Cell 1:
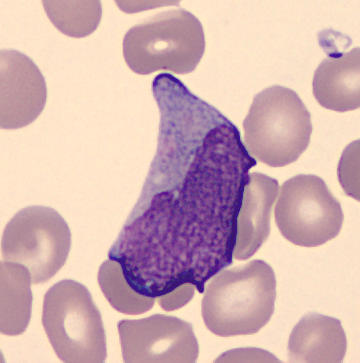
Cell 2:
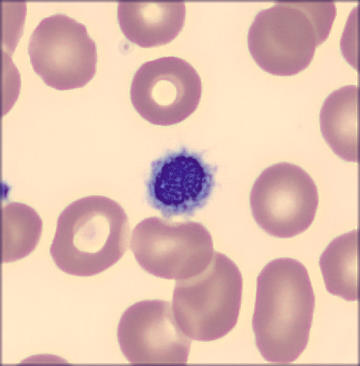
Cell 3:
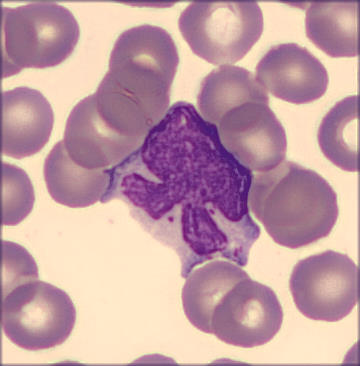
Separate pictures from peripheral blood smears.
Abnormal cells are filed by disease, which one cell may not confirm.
Cell 1: myeloblast
Cell 2: giant platelet
Cell 3: hyperbasophilic/activated lymphocyte